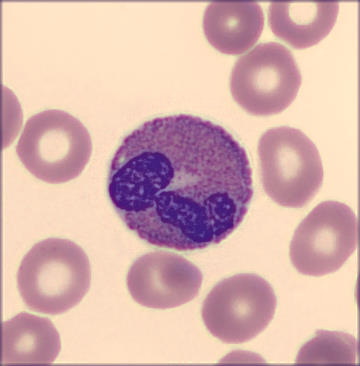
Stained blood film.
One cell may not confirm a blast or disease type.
The cell is an eosinophil.